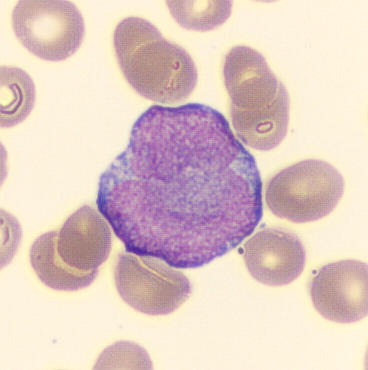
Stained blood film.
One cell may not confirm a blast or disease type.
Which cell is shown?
Acute promyelocytic leukemia (AML-M3) cell.